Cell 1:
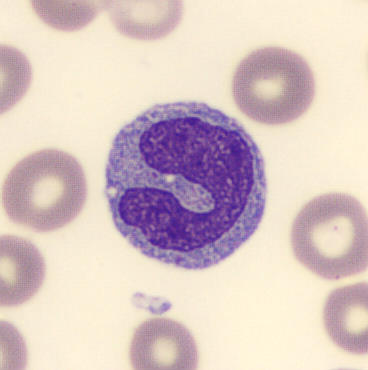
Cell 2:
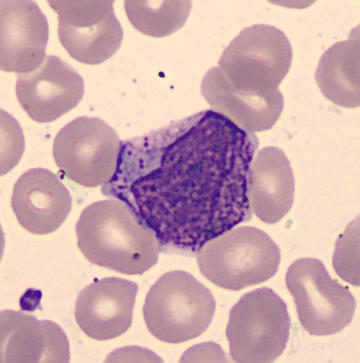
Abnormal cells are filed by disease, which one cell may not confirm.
Stained blood films; one typed cell per picture, not always from one patient.
Cell 1: monocyte
Cell 2: myelocyte